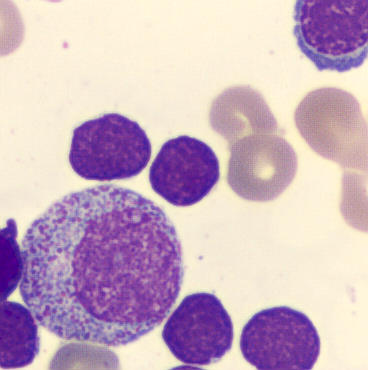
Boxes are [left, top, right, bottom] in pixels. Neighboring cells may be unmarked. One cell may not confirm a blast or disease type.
Stained blood film.
4 cells are marked: follicular lymphoma cell (3) and myelocyte (1).
Myelocyte: [30, 190, 175, 345]
Follicular lymphoma cell: [66, 110, 152, 183]
Follicular lymphoma cell: [148, 134, 222, 206]
Follicular lymphoma cell: [160, 291, 234, 367]